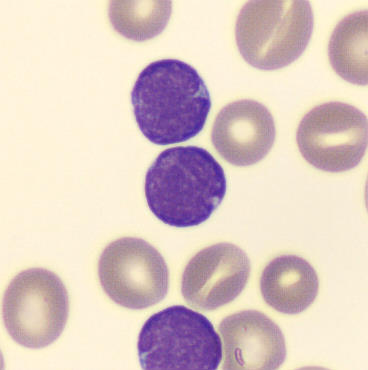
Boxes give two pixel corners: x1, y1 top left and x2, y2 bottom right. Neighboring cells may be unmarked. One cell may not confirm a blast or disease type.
Microscope photo of a blood film.
Follicular lymphoma cell: x1=127 y1=56 x2=215 y2=145
Follicular lymphoma cell: x1=140 y1=143 x2=229 y2=228